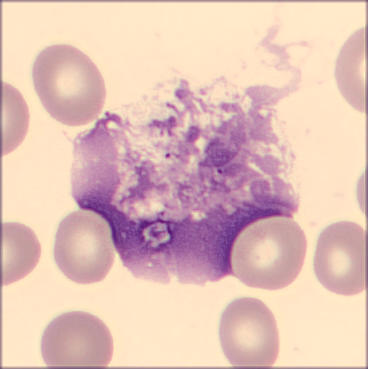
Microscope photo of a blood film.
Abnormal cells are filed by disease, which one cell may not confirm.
The cell is a lysed cell.